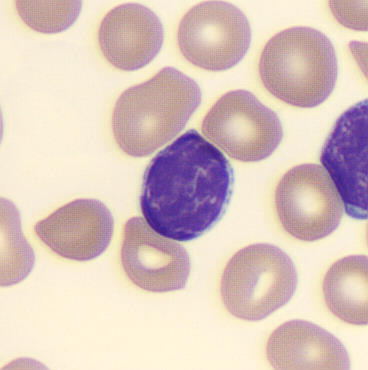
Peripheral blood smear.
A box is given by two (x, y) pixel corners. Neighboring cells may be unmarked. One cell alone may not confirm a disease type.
Chronic lymphocytic leukemia cell: (138, 126)-(237, 244)
Chronic lymphocytic leukemia cell: (318, 92)-(368, 222)